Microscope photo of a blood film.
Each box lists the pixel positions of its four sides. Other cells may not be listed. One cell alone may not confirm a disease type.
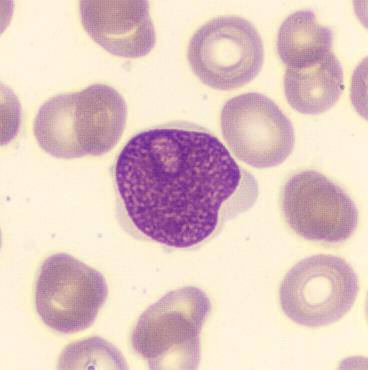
Lymphoblast: left=109, top=118, right=249, bottom=251